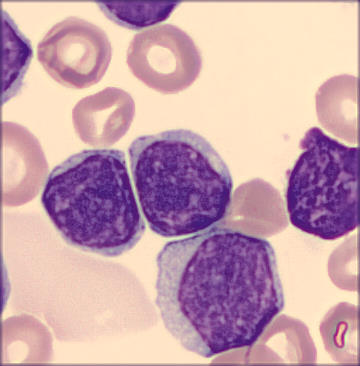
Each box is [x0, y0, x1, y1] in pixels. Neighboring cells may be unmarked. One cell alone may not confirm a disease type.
Stained blood film.
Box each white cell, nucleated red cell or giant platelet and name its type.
Chronic lymphocytic leukemia cell: [41, 147, 143, 255]
Chronic lymphocytic leukemia cell: [129, 126, 232, 238]
Chronic lymphocytic leukemia cell: [154, 223, 285, 357]
Lysed cell: [277, 133, 360, 225]
4 cells are marked: chronic lymphocytic leukemia cell (3) and lysed cell (1).